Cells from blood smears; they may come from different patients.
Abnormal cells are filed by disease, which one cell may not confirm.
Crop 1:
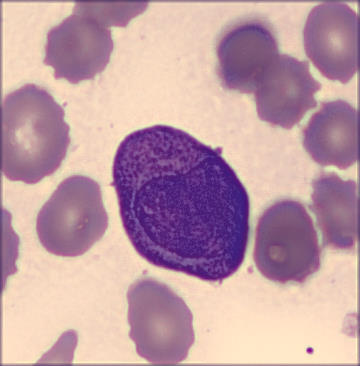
Acute promyelocytic leukemia (AML-M3) cell.
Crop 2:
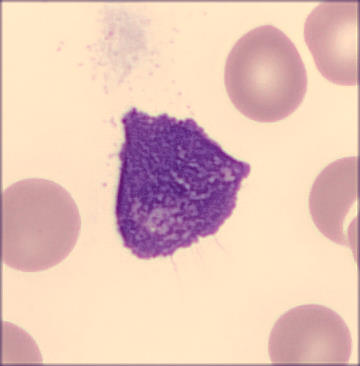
Lysed cell.